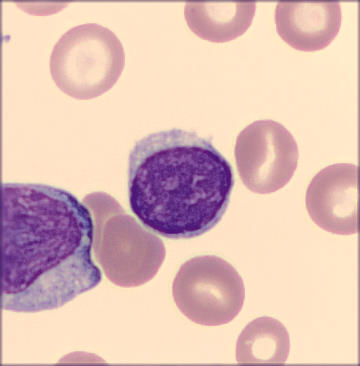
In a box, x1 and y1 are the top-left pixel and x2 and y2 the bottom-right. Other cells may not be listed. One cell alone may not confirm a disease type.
Stained blood film.
Chronic lymphocytic leukemia cell: x1=126 y1=125 x2=233 y2=238